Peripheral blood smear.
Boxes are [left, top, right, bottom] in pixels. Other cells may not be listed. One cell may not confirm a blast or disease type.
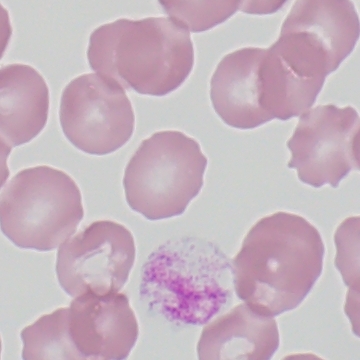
[138, 231, 234, 328]: giant platelet